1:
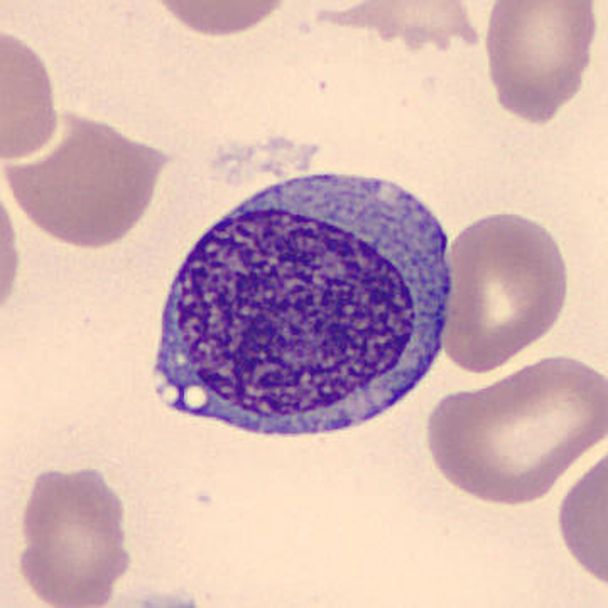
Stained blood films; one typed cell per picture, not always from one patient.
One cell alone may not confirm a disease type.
Monoblast.
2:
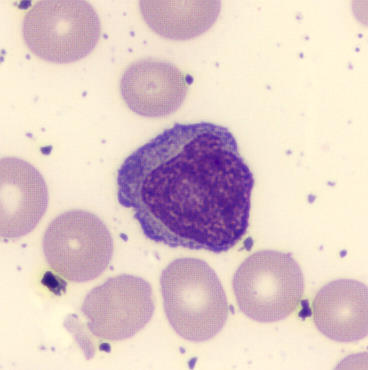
Lymphoblast.
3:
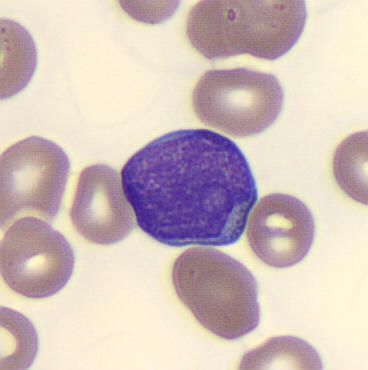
Undifferentiated blast.